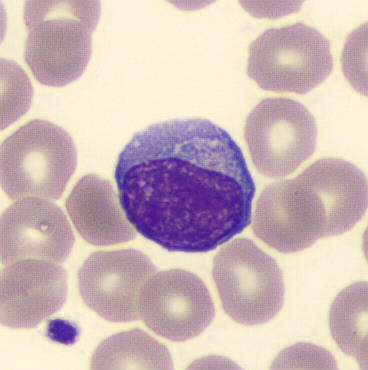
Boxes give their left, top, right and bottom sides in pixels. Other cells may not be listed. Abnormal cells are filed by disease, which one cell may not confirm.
Stained blood film.
Hyperbasophilic/activated lymphocyte: left=113, top=116, right=257, bottom=256